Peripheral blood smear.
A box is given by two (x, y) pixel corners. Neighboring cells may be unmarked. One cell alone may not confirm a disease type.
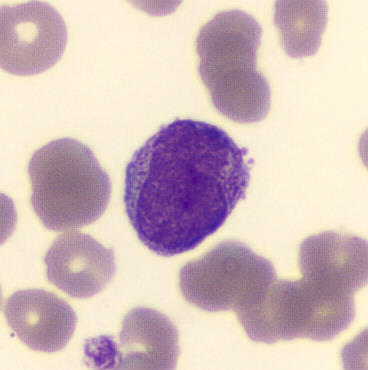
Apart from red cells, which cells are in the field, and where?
Acute promyelocytic leukemia (AML-M3) cell: (122, 117)-(253, 258)